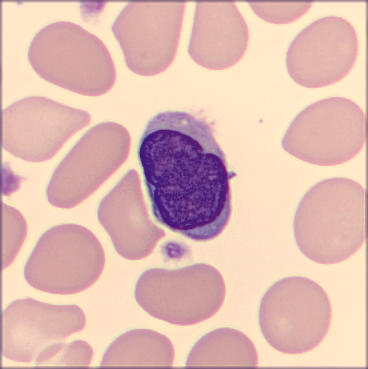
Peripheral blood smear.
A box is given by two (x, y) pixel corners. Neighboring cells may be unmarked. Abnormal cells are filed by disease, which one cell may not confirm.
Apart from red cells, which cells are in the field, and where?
Sézary cell: (135, 107)-(233, 240)